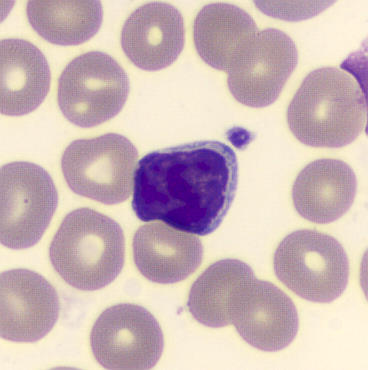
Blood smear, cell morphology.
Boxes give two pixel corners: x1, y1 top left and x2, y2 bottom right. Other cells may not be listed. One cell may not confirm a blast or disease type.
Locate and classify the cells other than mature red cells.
Chronic lymphocytic leukemia cell: x1=131 y1=135 x2=241 y2=236